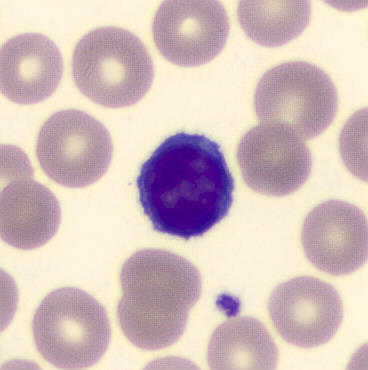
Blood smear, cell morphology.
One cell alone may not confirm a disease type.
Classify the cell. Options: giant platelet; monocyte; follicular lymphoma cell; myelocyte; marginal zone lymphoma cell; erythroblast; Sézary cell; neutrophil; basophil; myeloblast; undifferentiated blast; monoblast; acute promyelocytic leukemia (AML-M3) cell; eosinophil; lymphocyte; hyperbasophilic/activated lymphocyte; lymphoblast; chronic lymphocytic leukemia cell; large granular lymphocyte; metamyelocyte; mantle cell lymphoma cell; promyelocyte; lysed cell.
This is a lymphocyte.